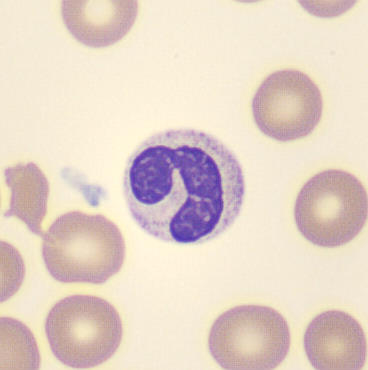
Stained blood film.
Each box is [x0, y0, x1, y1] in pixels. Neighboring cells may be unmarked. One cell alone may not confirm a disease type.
Neutrophil: [122, 125, 246, 245]